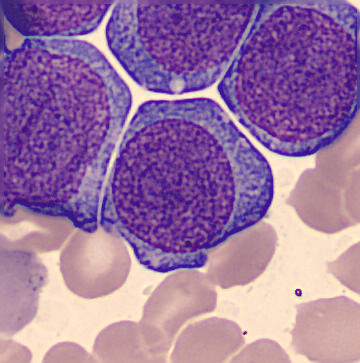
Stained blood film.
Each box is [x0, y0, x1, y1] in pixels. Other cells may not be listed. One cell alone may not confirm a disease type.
Monoblast: [0, 36, 126, 234]
Monoblast: [100, 98, 273, 275]
Monoblast: [221, 3, 360, 158]
3 cells are marked: monoblast (3).